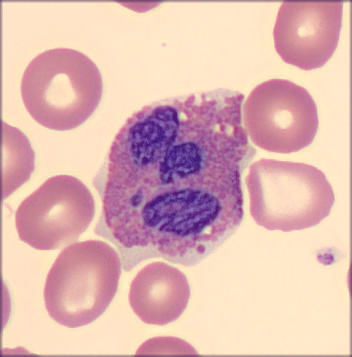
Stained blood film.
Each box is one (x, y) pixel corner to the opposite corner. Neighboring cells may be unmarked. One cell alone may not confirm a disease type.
Eosinophil: (94, 88) to (251, 271)